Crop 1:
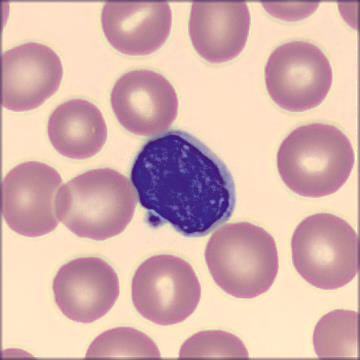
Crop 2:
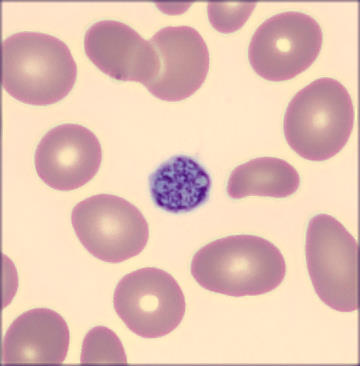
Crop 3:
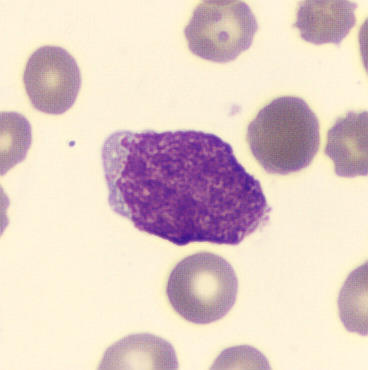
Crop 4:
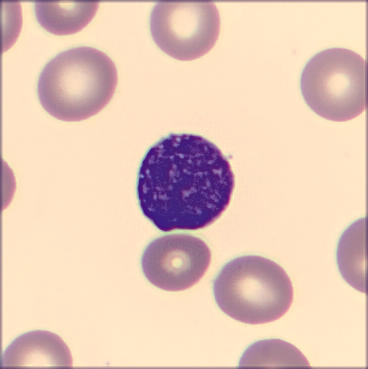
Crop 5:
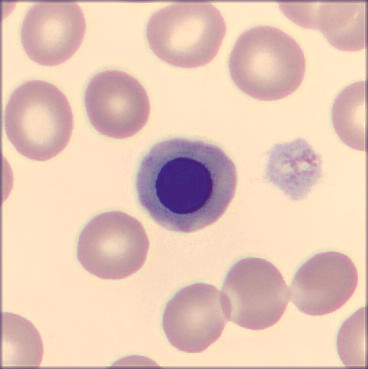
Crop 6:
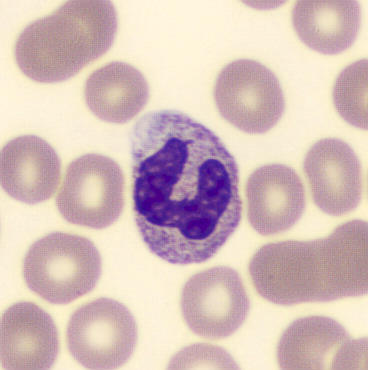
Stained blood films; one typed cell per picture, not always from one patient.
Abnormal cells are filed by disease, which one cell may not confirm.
Crop 1: chronic lymphocytic leukemia cell
Crop 2: giant platelet
Crop 3: acute promyelocytic leukemia (AML-M3) cell
Crop 4: lymphoblast
Crop 5: erythroblast
Crop 6: neutrophil